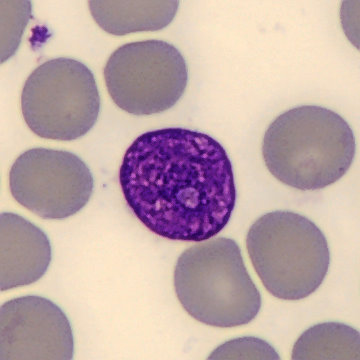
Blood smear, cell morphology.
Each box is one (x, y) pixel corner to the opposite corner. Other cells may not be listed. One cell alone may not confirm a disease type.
Follicular lymphoma cell: (116, 123) to (240, 245)